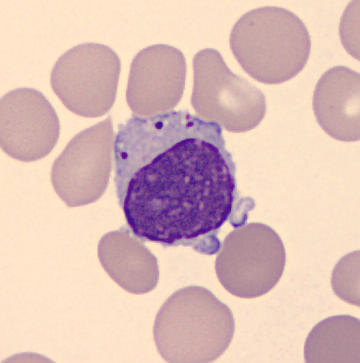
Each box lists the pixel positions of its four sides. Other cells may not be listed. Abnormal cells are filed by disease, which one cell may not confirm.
Microscope photo of a blood film.
Large granular lymphocyte: left=111, top=108, right=238, bottom=251